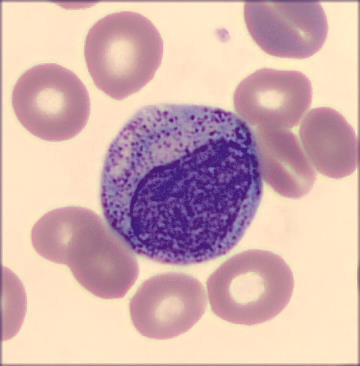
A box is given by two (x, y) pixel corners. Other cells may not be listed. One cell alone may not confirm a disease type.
Peripheral blood smear.
(97, 102)-(265, 266): myelocyte